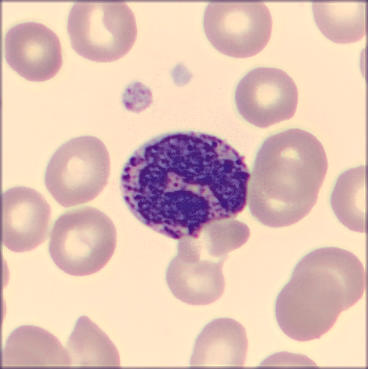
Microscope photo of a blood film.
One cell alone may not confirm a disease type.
The cell is a basophil.